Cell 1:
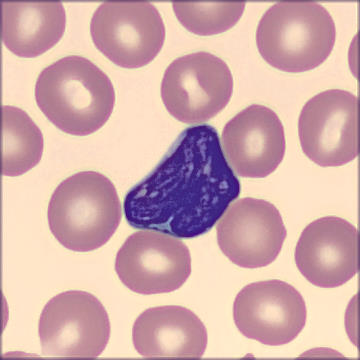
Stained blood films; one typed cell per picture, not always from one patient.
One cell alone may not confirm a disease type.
Chronic lymphocytic leukemia cell.
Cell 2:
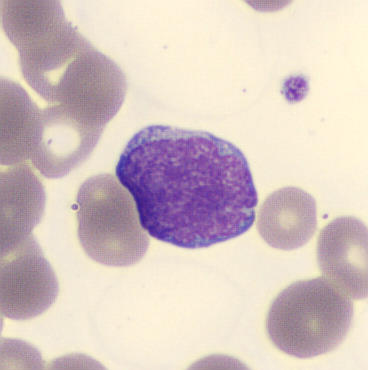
Monoblast.
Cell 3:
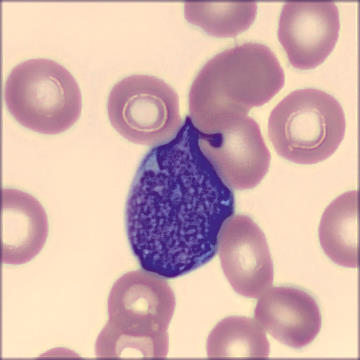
Undifferentiated blast.